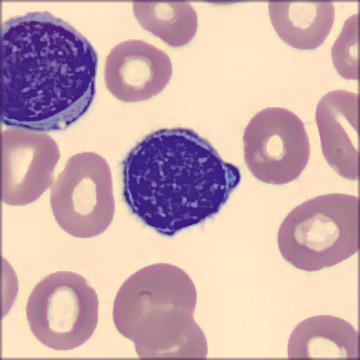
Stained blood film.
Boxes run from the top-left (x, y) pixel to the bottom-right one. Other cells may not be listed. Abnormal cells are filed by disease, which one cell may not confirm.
(0, 2) to (102, 154): acute promyelocytic leukemia (AML-M3) cell
(119, 125) to (239, 237): lymphocyte